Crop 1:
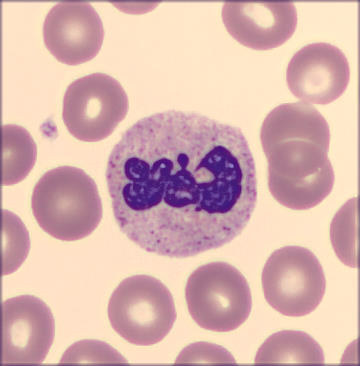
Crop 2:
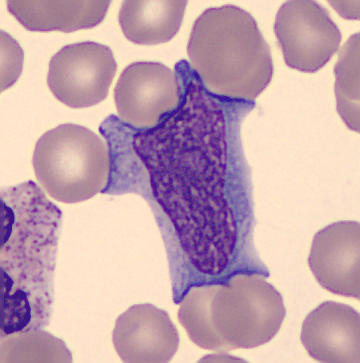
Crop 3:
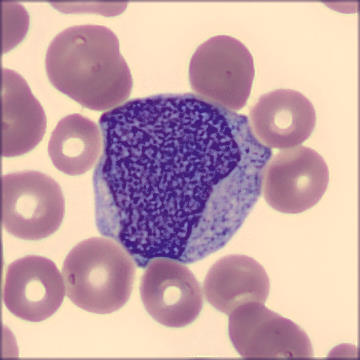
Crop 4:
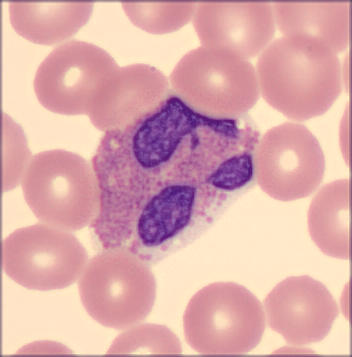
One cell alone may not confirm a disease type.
Cells from blood smears; they may come from different patients.
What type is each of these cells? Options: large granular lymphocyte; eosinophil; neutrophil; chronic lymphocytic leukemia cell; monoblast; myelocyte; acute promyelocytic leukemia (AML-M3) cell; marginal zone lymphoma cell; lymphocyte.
Crop 1: neutrophil
Crop 2: large granular lymphocyte
Crop 3: acute promyelocytic leukemia (AML-M3) cell
Crop 4: eosinophil